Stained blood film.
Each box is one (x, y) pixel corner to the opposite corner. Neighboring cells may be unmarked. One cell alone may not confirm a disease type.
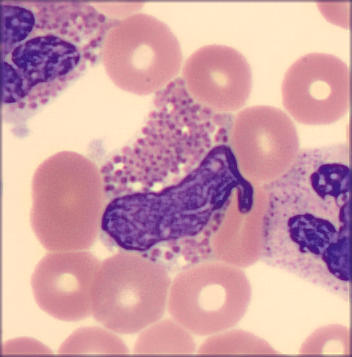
3 cells are marked: eosinophil (3).
(0, 0) to (108, 132): eosinophil
(99, 79) to (254, 267): eosinophil
(257, 141) to (352, 303): eosinophil